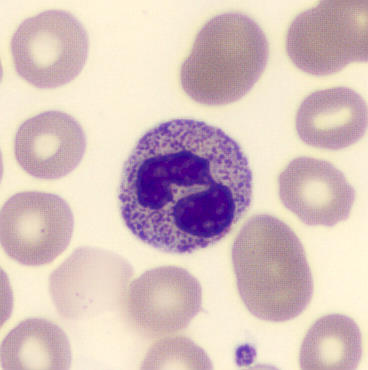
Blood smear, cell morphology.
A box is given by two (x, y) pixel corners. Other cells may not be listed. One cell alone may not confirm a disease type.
Neutrophil: (115, 115)-(256, 258)